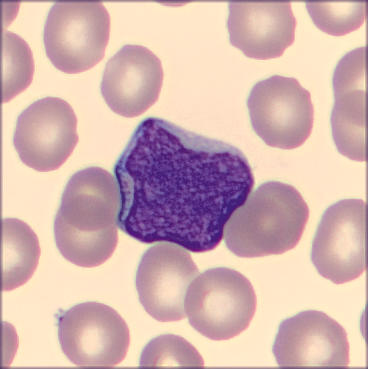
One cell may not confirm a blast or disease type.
Stained blood film.
Lymphoblast.